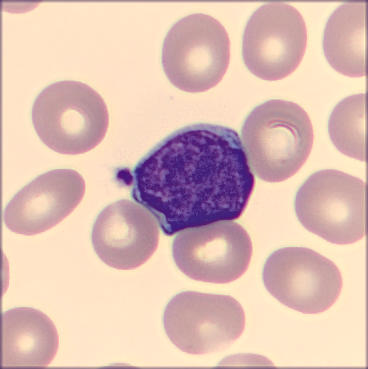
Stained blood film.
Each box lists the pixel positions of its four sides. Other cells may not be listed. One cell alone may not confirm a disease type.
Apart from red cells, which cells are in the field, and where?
Chronic lymphocytic leukemia cell: left=132, top=121, right=253, bottom=238